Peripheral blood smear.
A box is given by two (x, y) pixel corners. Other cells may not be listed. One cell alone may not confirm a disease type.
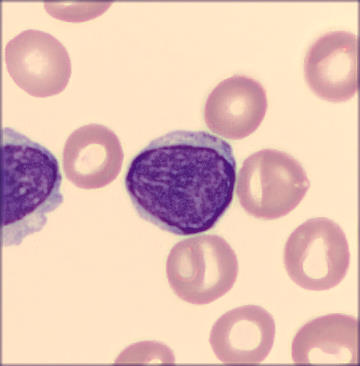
Chronic lymphocytic leukemia cell: (0, 144)-(55, 241)
Chronic lymphocytic leukemia cell: (125, 126)-(236, 235)